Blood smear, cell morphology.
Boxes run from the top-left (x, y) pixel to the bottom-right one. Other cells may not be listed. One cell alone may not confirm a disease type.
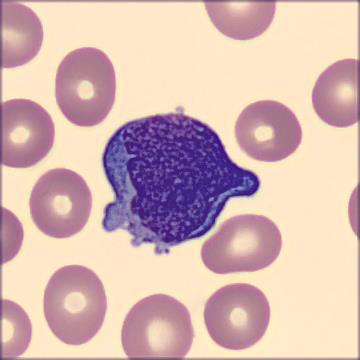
(99, 108) to (248, 253): acute promyelocytic leukemia (AML-M3) cell